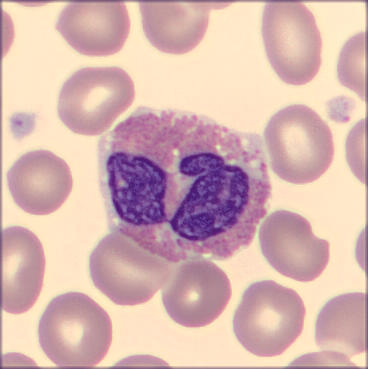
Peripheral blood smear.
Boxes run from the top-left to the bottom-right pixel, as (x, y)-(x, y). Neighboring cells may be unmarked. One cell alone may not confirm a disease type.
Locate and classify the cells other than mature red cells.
Eosinophil: (96, 103)-(268, 263)